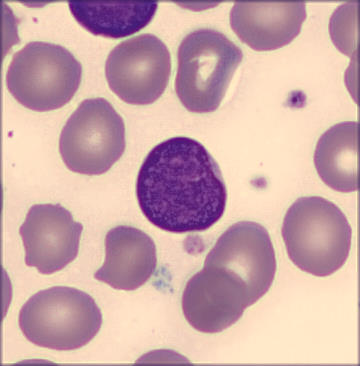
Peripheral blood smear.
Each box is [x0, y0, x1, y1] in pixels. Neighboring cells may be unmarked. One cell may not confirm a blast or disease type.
Follicular lymphoma cell: [133, 134, 227, 233]